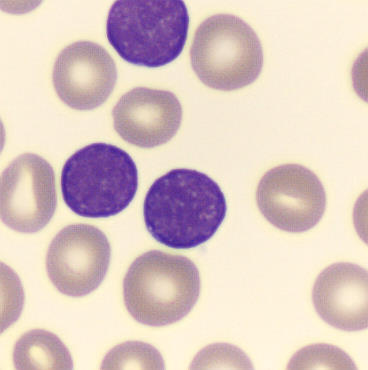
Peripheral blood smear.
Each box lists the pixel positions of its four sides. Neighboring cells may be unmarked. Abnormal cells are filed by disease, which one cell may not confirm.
Follicular lymphoma cell: left=58, top=140, right=141, bottom=219
Follicular lymphoma cell: left=139, top=165, right=228, bottom=249